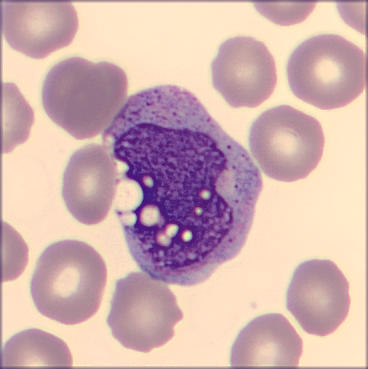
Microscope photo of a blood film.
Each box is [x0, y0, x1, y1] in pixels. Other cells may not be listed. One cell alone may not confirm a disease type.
Monocyte: [100, 82, 261, 289]